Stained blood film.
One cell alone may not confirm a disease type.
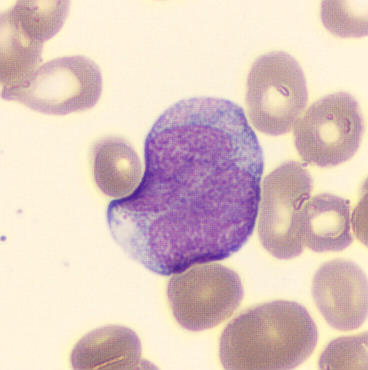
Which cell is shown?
The cell is an acute promyelocytic leukemia (AML-M3) cell.